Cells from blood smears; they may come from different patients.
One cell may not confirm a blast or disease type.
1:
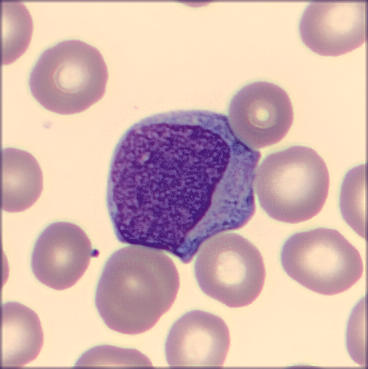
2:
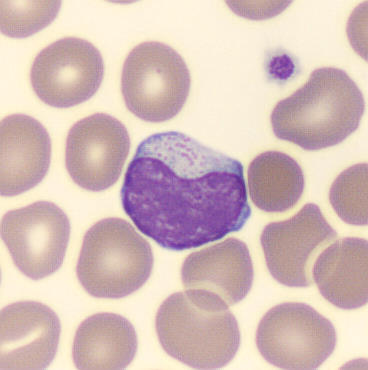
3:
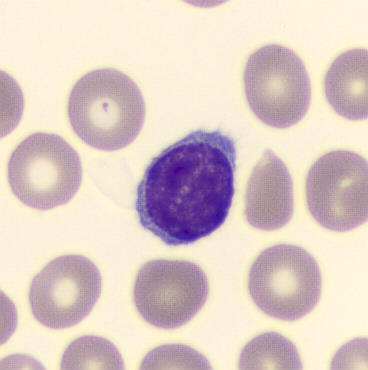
1: myeloblast
2: large granular lymphocyte
3: chronic lymphocytic leukemia cell